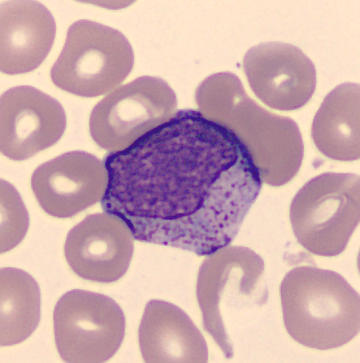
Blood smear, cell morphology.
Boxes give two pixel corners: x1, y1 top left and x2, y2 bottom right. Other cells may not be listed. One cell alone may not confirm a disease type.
Myelocyte: x1=98 y1=108 x2=262 y2=256